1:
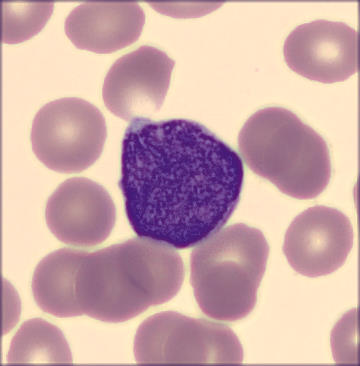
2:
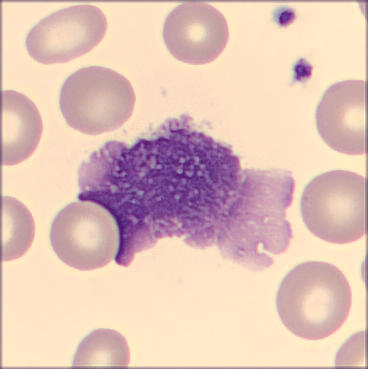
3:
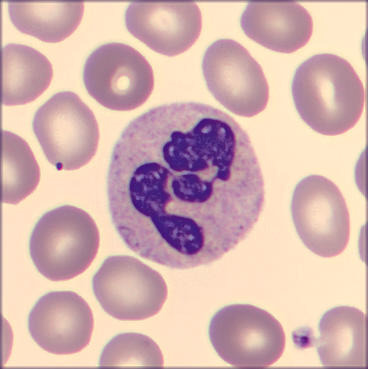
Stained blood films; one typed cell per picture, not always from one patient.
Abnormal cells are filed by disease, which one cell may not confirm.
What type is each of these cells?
1: acute promyelocytic leukemia (AML-M3) cell
2: lysed cell
3: neutrophil